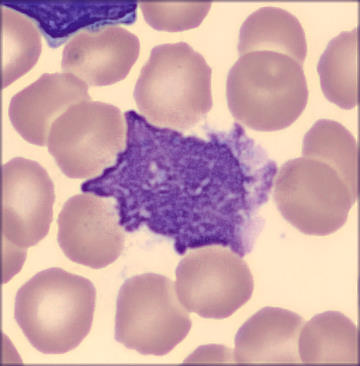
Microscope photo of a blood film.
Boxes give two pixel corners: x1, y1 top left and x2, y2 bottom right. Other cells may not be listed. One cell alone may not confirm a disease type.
Lysed cell: x1=90 y1=112 x2=273 y2=259